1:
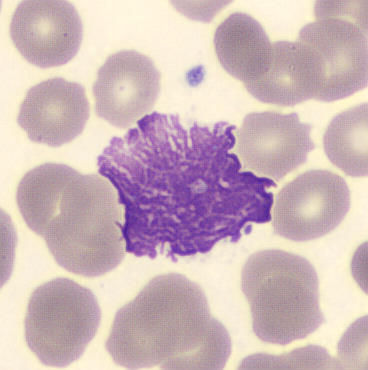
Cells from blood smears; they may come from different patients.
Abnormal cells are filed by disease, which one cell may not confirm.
Lysed cell.
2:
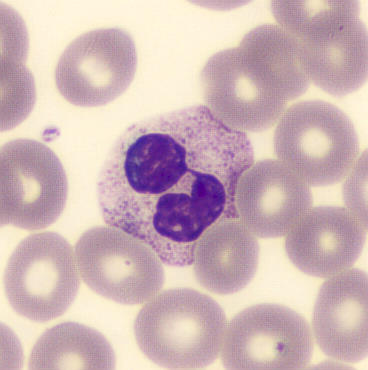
Neutrophil.
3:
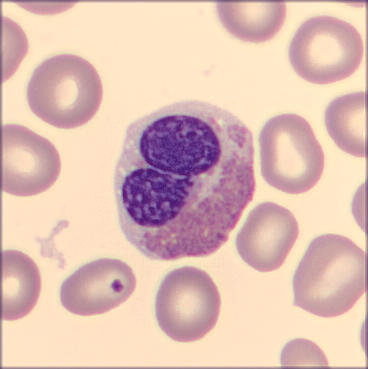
Eosinophil.
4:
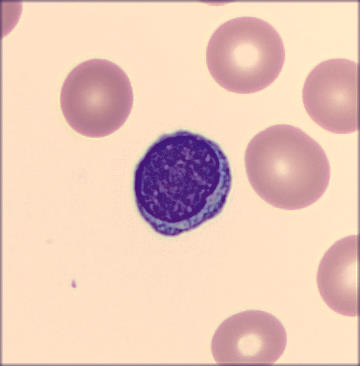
Lymphocyte.
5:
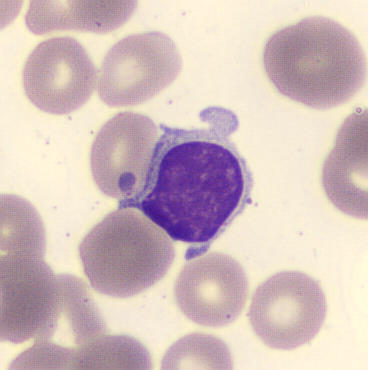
Lymphocyte.
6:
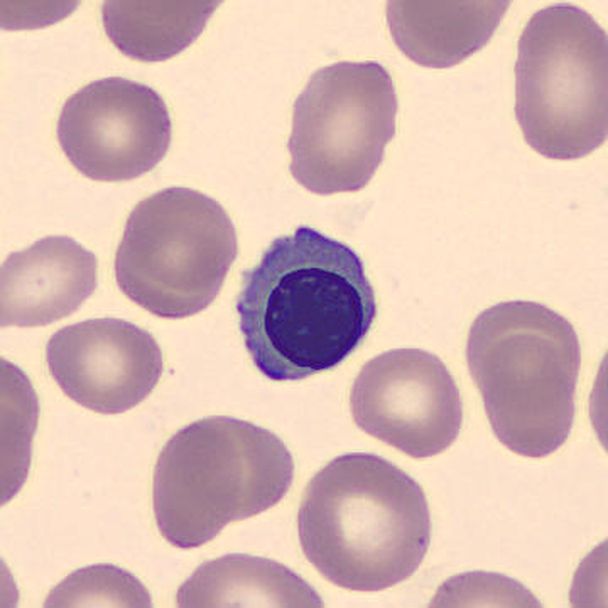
Erythroblast.
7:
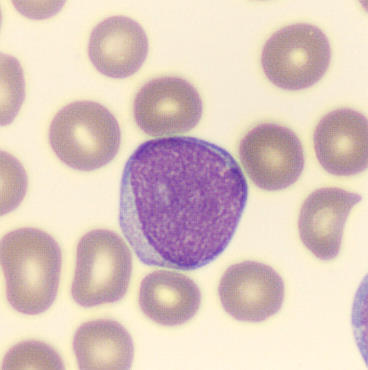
Undifferentiated blast.
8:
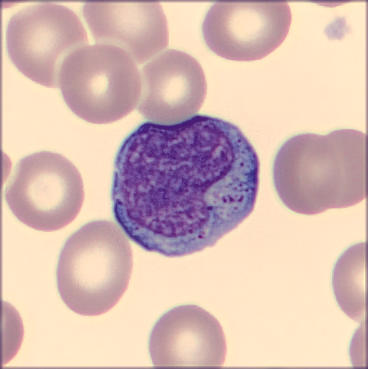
Hyperbasophilic/activated lymphocyte.